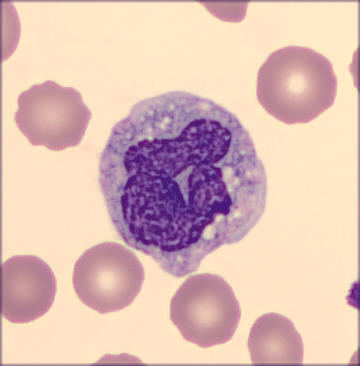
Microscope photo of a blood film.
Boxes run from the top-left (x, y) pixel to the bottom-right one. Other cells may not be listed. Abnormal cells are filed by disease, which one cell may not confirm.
(94, 88) to (268, 278): monocyte